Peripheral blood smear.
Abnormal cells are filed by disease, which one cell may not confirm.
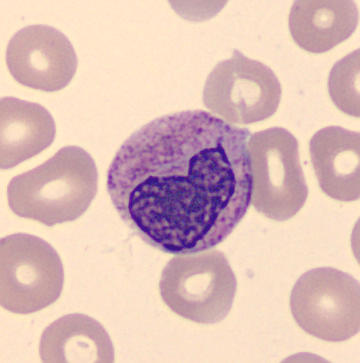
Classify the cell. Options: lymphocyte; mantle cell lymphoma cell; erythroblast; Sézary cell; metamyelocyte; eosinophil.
Metamyelocyte.